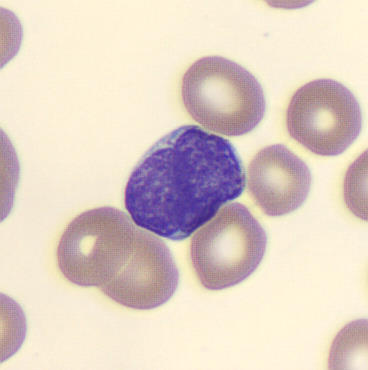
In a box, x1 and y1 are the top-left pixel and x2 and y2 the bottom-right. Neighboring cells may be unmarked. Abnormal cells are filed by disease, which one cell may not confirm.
Peripheral blood smear.
x1=123 y1=121 x2=247 y2=243: undifferentiated blast